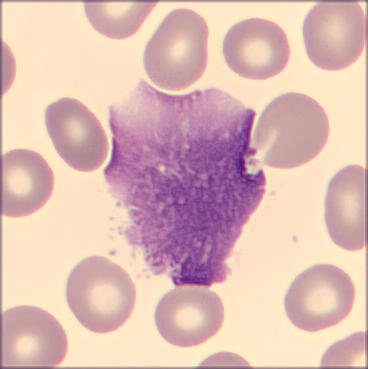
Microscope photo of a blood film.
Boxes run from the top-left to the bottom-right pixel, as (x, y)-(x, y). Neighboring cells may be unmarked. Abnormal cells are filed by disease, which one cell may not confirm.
Lysed cell: (104, 86)-(264, 288)